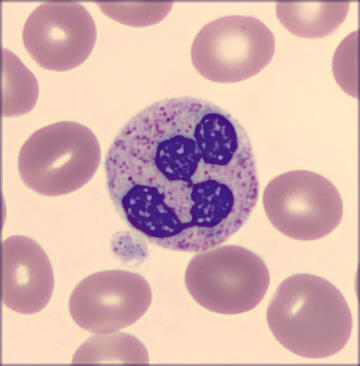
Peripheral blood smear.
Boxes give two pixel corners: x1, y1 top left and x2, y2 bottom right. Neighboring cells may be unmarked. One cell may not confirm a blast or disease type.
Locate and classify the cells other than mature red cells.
Neutrophil: x1=103 y1=96 x2=258 y2=254